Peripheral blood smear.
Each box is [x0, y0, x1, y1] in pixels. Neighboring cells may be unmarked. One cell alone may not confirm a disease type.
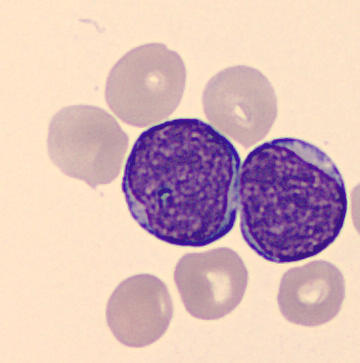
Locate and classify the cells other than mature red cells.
Lymphoblast: [120, 116, 243, 249]
Lymphoblast: [235, 135, 348, 264]